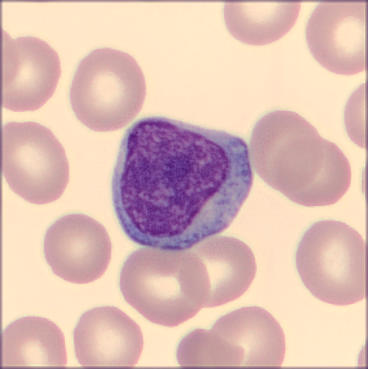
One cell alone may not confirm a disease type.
Blood smear, cell morphology.
The cell is a hyperbasophilic/activated lymphocyte.